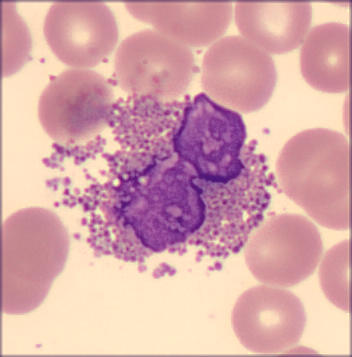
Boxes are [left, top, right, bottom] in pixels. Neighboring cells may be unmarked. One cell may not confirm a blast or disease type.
Peripheral blood smear.
[49, 92, 271, 267]: eosinophil